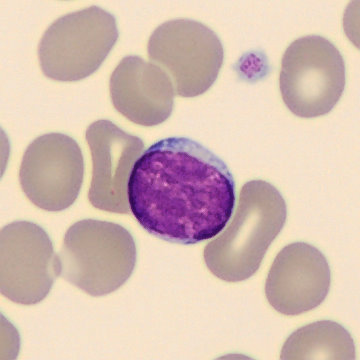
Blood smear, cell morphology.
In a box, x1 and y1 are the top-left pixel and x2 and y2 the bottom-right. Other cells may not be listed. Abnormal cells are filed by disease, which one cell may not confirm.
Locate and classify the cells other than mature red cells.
Chronic lymphocytic leukemia cell: x1=126 y1=132 x2=238 y2=246